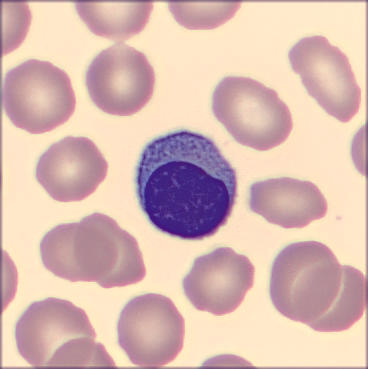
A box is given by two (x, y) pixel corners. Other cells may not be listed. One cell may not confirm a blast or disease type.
Blood smear, cell morphology.
Lymphocyte: (133, 127)-(237, 241)